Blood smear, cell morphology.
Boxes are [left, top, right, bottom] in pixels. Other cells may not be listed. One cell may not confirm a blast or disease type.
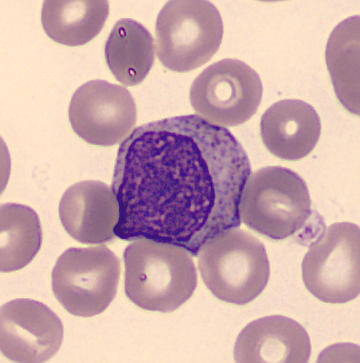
Myelocyte: [108, 114, 251, 256]